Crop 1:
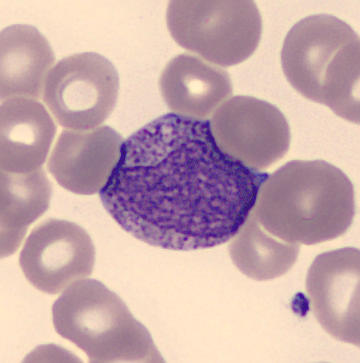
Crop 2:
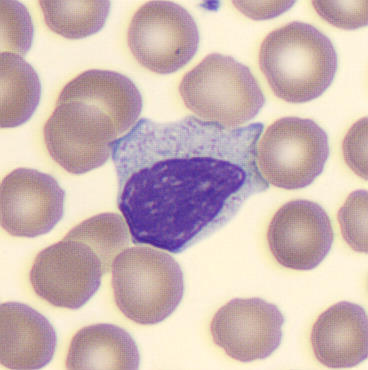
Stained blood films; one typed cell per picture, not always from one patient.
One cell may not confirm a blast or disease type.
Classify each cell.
Crop 1: myelocyte
Crop 2: large granular lymphocyte